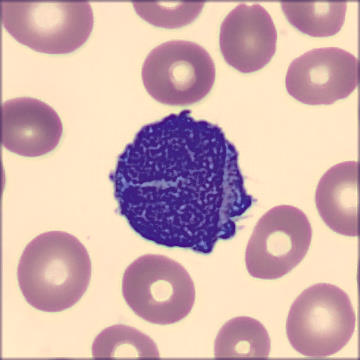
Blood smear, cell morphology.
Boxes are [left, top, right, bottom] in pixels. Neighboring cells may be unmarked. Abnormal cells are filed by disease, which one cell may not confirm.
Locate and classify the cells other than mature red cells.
Acute promyelocytic leukemia (AML-M3) cell: [108, 110, 253, 255]